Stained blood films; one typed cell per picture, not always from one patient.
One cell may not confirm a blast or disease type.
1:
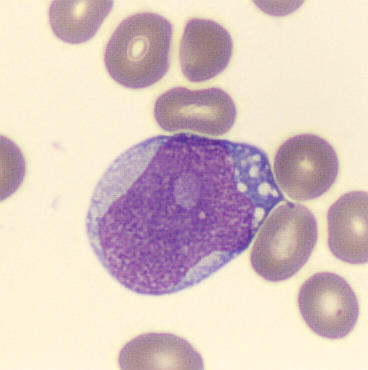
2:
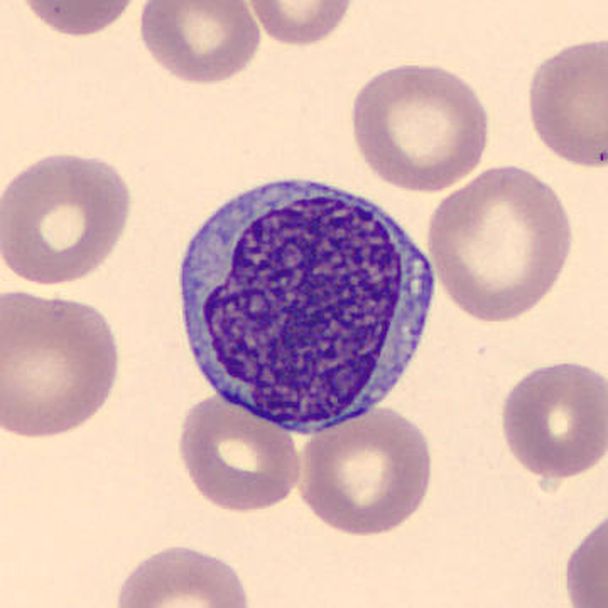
1: undifferentiated blast
2: monoblast